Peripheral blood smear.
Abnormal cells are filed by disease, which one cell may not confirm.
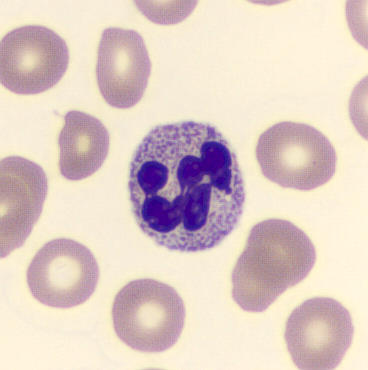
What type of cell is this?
Neutrophil.